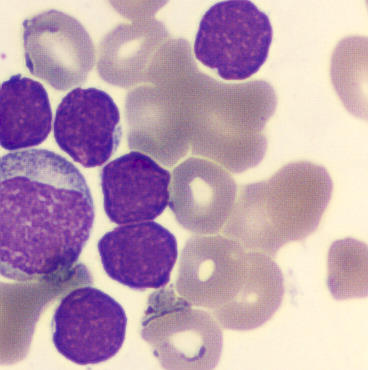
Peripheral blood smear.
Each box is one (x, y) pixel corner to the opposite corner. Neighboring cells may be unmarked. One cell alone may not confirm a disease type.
7 cells are marked: follicular lymphoma cell (6) and myelocyte (1).
Follicular lymphoma cell: (0, 70) to (55, 142)
Myelocyte: (0, 154) to (99, 270)
Follicular lymphoma cell: (49, 286) to (129, 365)
Follicular lymphoma cell: (51, 87) to (121, 167)
Follicular lymphoma cell: (96, 220) to (177, 290)
Follicular lymphoma cell: (99, 151) to (172, 224)
Follicular lymphoma cell: (192, 0) to (276, 80)